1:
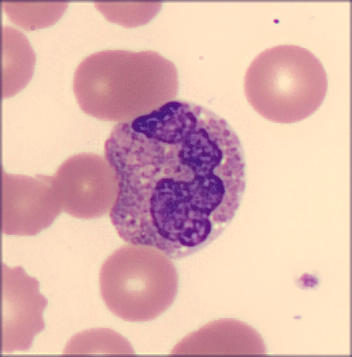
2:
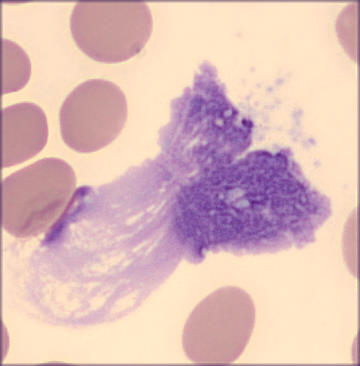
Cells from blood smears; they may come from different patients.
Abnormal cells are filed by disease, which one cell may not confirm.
1: eosinophil
2: lysed cell